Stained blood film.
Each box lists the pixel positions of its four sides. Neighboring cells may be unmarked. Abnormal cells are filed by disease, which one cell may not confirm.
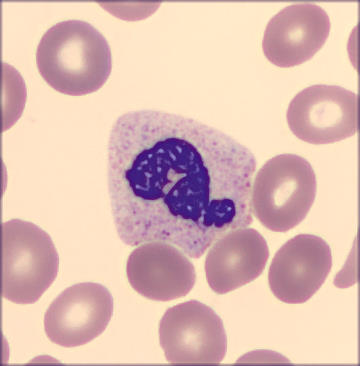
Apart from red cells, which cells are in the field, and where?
Neutrophil: left=103, top=108, right=252, bottom=261